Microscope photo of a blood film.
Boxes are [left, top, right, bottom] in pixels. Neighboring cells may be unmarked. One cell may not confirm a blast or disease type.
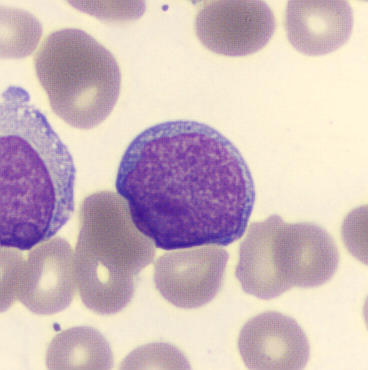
Undifferentiated blast: [116, 117, 261, 251]